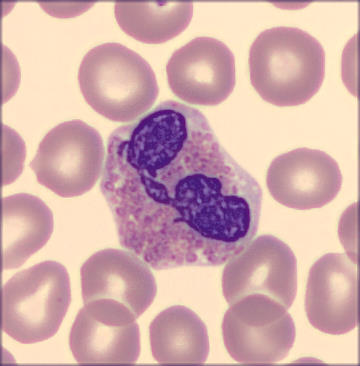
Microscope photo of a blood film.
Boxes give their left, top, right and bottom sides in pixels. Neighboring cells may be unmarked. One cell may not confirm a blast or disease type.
Eosinophil: left=98, top=100, right=261, bottom=271